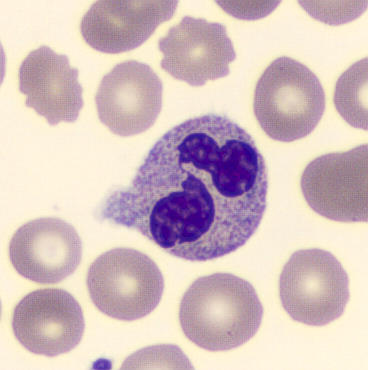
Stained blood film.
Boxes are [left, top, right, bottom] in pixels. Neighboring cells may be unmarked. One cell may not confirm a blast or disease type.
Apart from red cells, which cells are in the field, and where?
Neutrophil: [100, 112, 274, 264]